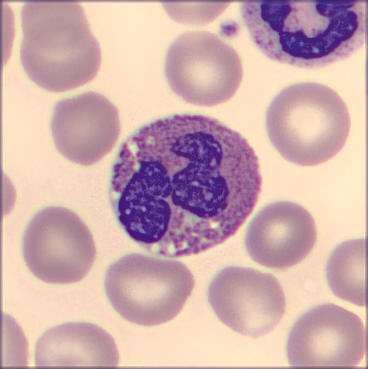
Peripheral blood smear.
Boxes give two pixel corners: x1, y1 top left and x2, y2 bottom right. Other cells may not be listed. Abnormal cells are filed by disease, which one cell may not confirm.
x1=107 y1=112 x2=262 y2=260: eosinophil